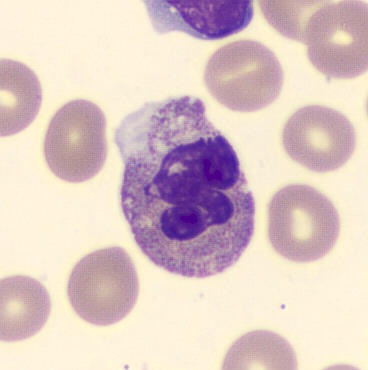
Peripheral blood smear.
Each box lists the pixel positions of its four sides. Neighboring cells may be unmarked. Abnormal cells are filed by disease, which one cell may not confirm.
Neutrophil: left=113, top=94, right=260, bottom=279